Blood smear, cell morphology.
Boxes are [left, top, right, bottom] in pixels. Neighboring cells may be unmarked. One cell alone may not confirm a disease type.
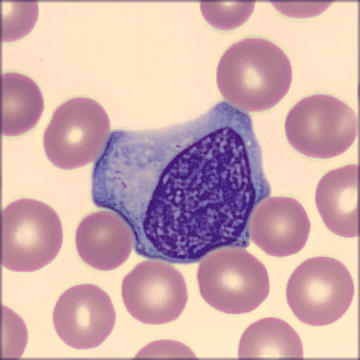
Hyperbasophilic/activated lymphocyte: [89, 101, 272, 266]